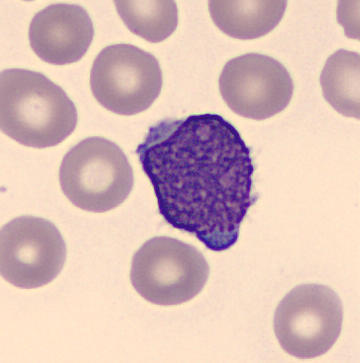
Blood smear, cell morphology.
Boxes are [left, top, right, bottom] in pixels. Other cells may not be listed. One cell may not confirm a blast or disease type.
[137, 111, 257, 253]: mantle cell lymphoma cell